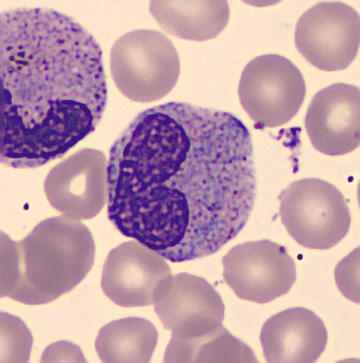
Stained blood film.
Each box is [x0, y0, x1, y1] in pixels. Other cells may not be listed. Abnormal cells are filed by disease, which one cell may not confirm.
Metamyelocyte: [104, 98, 257, 262]